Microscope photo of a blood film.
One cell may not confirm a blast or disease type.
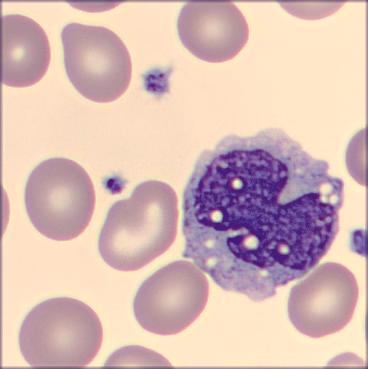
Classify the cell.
The cell is a monocyte.